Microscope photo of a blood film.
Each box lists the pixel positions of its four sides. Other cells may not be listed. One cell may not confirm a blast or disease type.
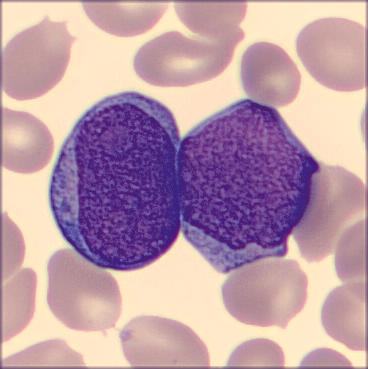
Myeloblast: left=46, top=89, right=184, bottom=273
Myeloblast: left=175, top=99, right=319, bottom=275